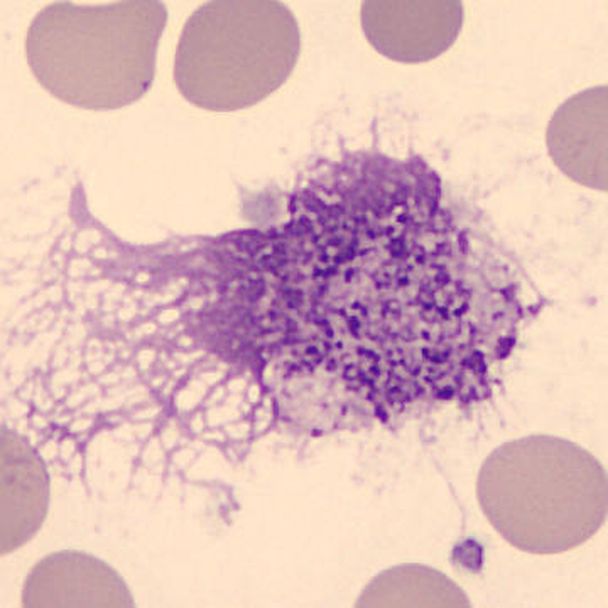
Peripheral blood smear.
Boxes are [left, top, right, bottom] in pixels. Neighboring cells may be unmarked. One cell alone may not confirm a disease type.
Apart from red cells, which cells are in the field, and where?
Lysed cell: [19, 135, 538, 569]